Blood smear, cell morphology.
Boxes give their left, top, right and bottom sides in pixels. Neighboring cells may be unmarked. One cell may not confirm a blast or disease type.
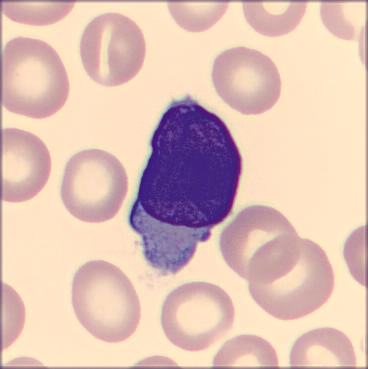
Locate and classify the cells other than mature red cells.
Sézary cell: left=127, top=94, right=242, bottom=278